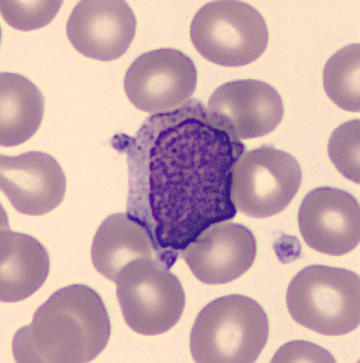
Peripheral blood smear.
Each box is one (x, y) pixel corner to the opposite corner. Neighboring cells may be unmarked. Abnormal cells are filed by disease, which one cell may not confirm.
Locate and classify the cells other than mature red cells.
Myelocyte: (127, 99) to (245, 258)